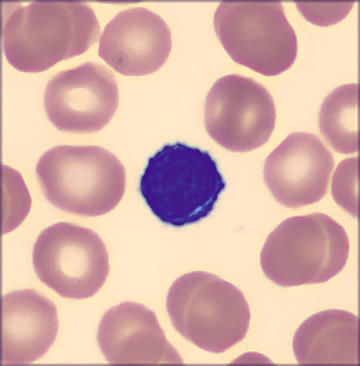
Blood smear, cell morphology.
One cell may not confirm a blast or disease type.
Cell type: lymphocyte.